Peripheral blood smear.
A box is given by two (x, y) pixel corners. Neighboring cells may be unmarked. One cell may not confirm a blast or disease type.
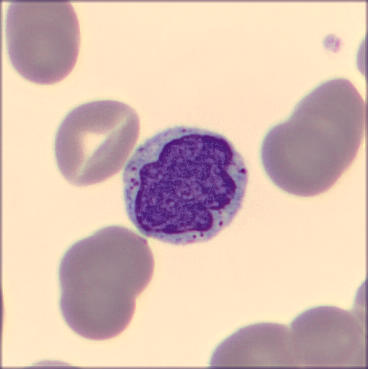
Large granular lymphocyte: (121, 124)-(249, 246)